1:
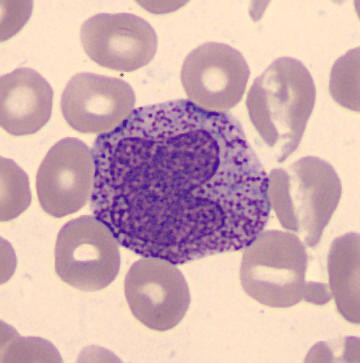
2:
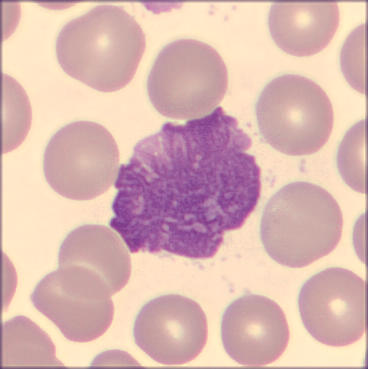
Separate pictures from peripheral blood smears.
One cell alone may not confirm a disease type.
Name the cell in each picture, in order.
1: promyelocyte
2: lysed cell